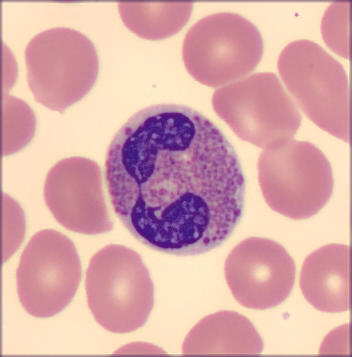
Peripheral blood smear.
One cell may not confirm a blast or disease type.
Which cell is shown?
This is an eosinophil.